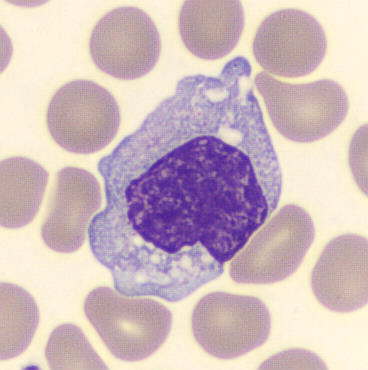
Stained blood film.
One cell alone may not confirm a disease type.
Cell type: monocyte.